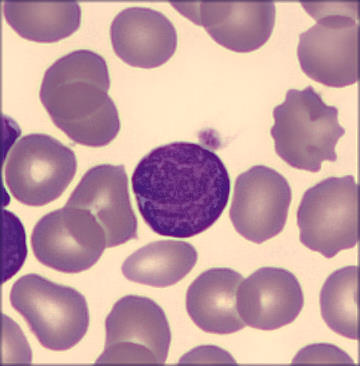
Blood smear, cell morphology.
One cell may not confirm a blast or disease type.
Follicular lymphoma cell.